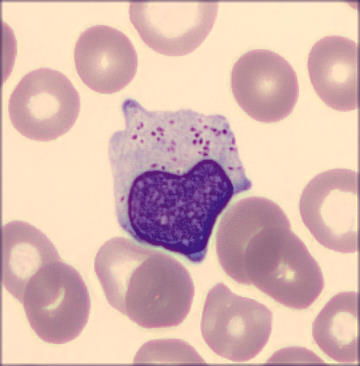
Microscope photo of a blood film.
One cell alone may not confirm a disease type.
Classified as a large granular lymphocyte.